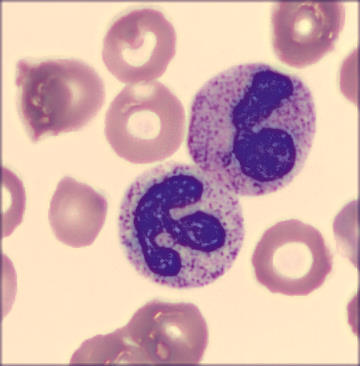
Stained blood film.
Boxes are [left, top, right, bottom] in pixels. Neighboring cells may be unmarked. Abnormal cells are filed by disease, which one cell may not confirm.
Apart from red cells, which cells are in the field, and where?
Neutrophil: [116, 160, 246, 292]
Neutrophil: [185, 59, 317, 199]